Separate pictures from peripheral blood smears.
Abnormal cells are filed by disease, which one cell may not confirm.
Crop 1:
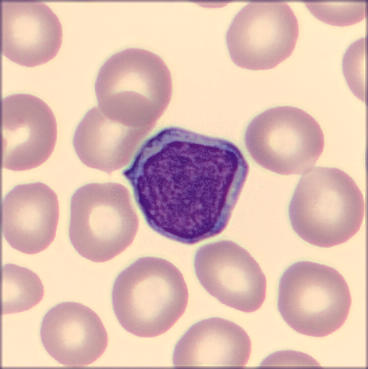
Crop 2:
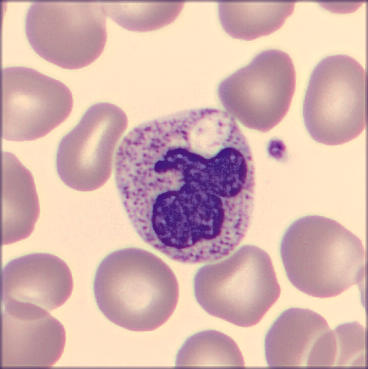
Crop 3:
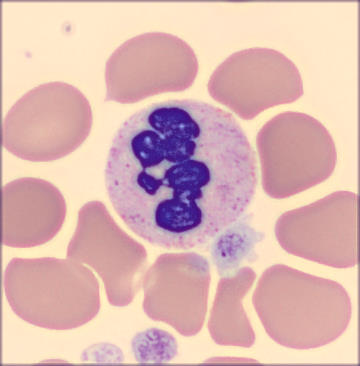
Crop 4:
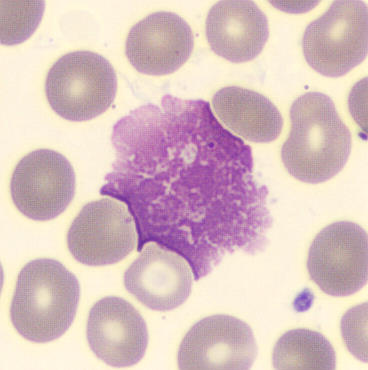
Crop 1: lymphocyte
Crop 2: neutrophil
Crop 3: neutrophil
Crop 4: lysed cell